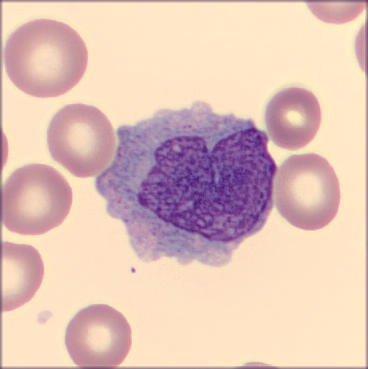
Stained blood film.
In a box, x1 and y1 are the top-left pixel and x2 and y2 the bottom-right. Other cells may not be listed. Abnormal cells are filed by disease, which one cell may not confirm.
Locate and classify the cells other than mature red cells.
Monocyte: x1=95 y1=100 x2=278 y2=269